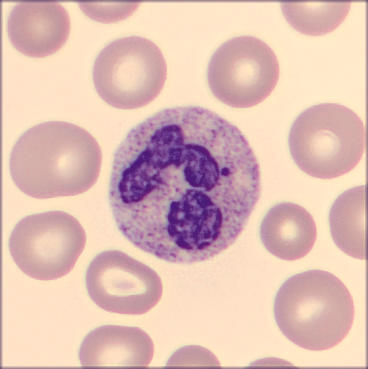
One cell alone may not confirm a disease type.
Peripheral blood smear.
This is a neutrophil.